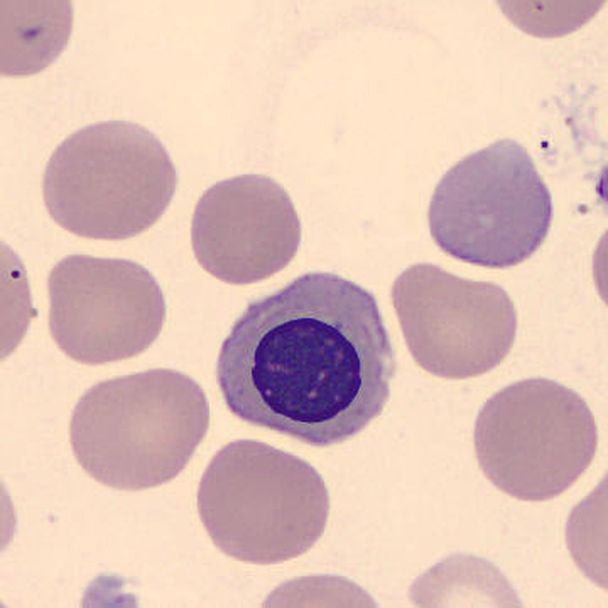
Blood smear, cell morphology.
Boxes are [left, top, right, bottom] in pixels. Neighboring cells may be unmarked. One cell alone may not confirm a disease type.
[218, 268, 395, 448]: erythroblast